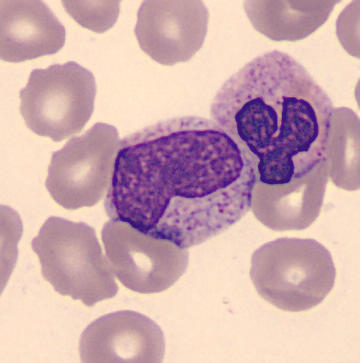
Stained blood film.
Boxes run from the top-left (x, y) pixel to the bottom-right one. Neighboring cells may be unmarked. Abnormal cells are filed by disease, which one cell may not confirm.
Metamyelocyte: (105, 112) to (257, 248)